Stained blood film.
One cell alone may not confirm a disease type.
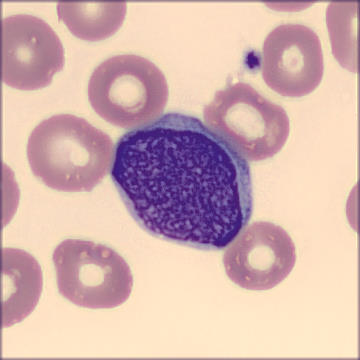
This is an undifferentiated blast.